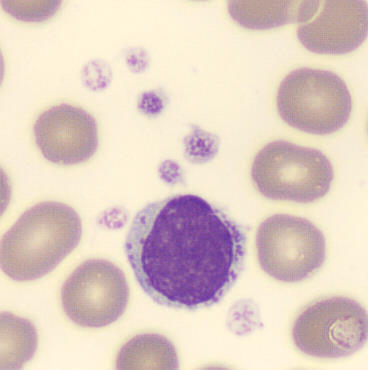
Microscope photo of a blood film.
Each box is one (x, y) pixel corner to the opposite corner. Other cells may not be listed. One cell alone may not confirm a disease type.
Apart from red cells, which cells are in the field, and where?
Large granular lymphocyte: (124, 191) to (247, 312)